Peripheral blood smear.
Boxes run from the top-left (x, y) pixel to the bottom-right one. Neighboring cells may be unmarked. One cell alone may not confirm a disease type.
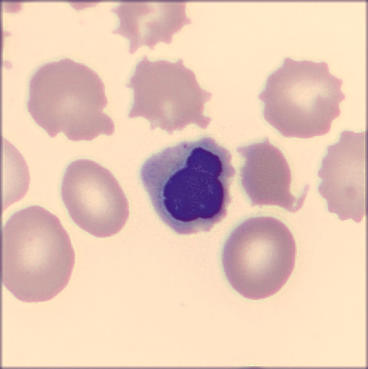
Erythroblast: (141, 135) to (232, 236)